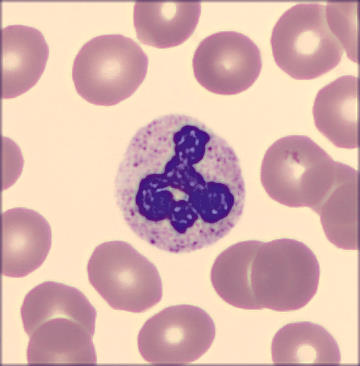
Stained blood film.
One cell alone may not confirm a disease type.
Neutrophil.